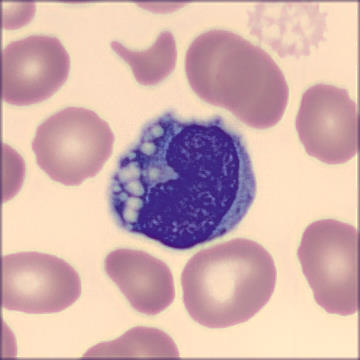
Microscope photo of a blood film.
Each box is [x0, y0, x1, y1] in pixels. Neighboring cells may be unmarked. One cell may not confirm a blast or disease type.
[105, 111, 259, 253]: monocyte